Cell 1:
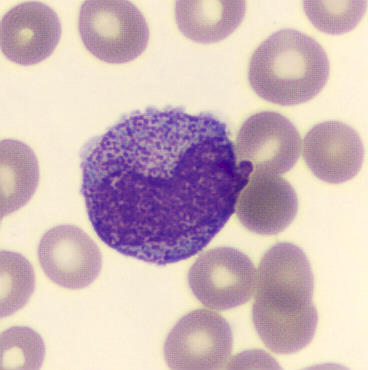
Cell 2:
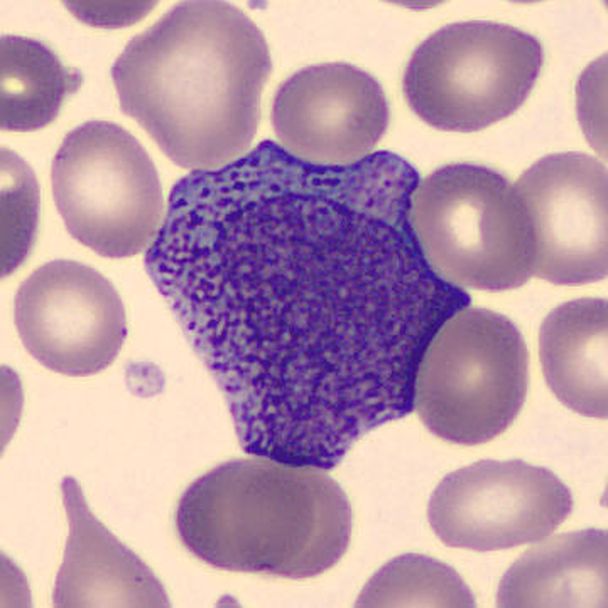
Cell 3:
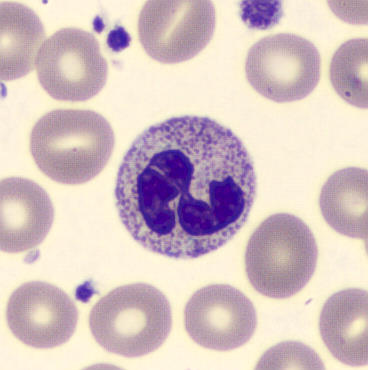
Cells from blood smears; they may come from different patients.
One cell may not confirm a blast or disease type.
Cell 1: promyelocyte
Cell 2: promyelocyte
Cell 3: neutrophil